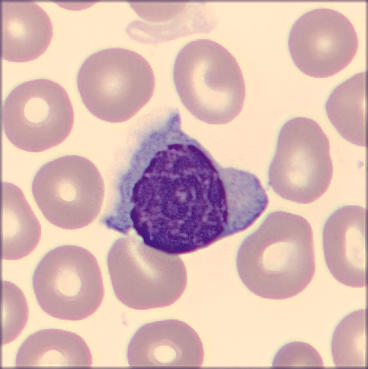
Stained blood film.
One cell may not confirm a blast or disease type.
Chronic lymphocytic leukemia cell.